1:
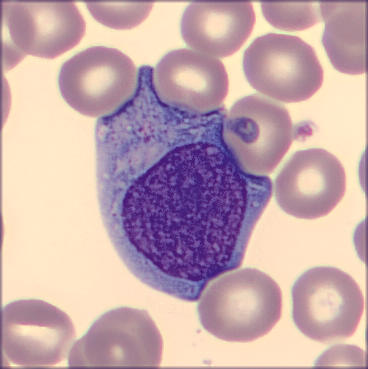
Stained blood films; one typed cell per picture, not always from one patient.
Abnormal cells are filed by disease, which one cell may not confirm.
Hyperbasophilic/activated lymphocyte.
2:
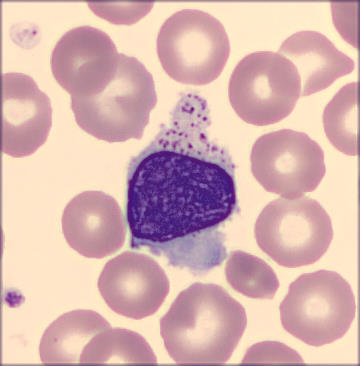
Large granular lymphocyte.
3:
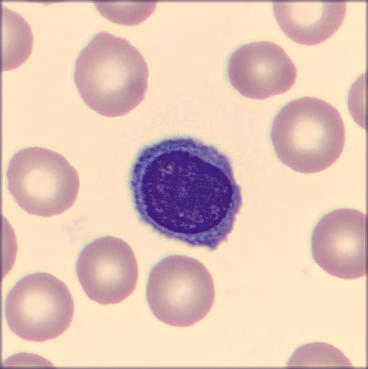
Lymphocyte.
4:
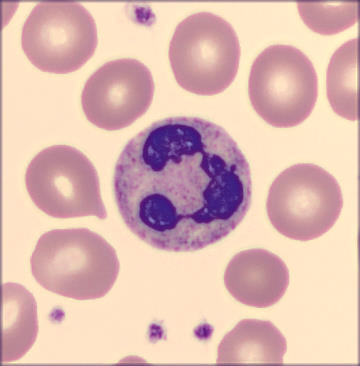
Neutrophil.
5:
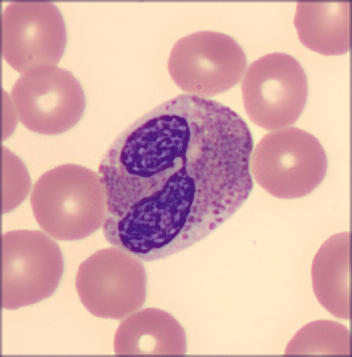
Eosinophil.
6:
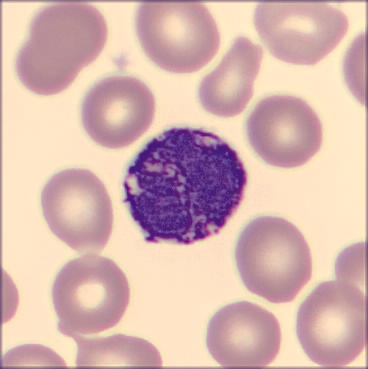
Basophil.